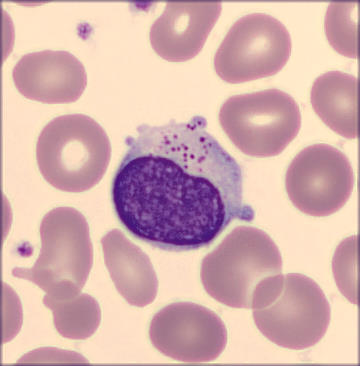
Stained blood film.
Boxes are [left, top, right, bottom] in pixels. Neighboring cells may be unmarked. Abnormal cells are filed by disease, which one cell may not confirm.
[108, 119, 243, 253]: large granular lymphocyte